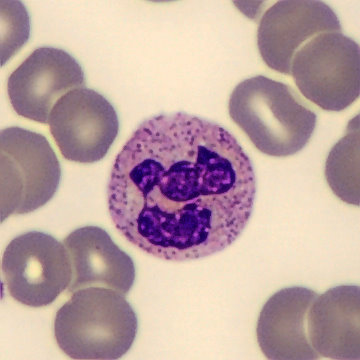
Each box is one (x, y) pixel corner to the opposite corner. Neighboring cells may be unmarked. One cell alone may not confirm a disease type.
Peripheral blood smear.
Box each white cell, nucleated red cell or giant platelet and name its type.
Neutrophil: (104, 108) to (260, 263)